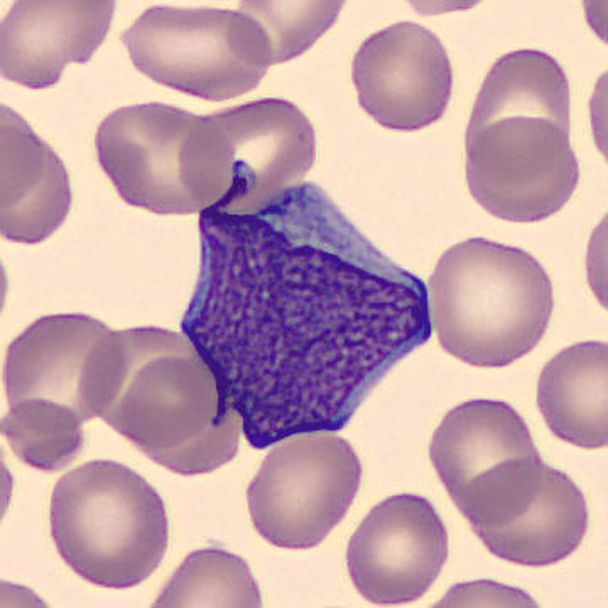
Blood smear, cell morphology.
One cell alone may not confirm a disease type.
Myeloblast.